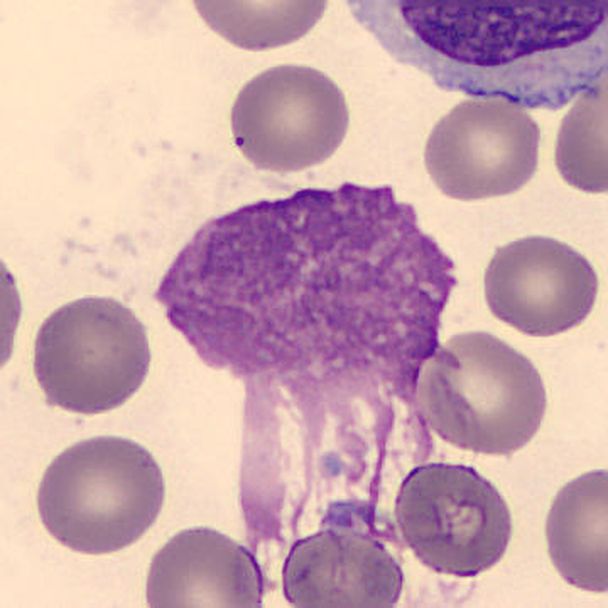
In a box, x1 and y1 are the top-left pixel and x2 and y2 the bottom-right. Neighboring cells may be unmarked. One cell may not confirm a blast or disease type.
Blood smear, cell morphology.
Lysed cell: x1=158 y1=176 x2=453 y2=406